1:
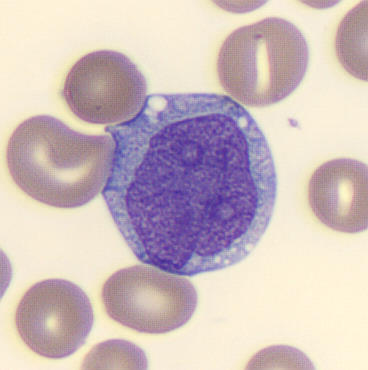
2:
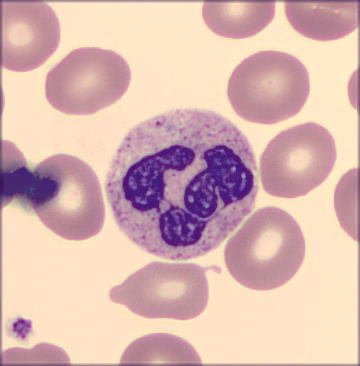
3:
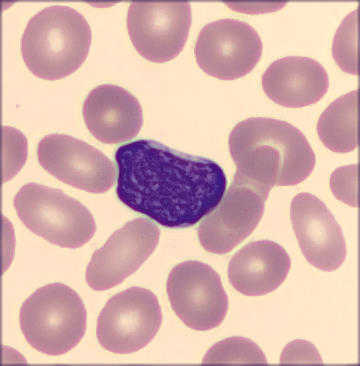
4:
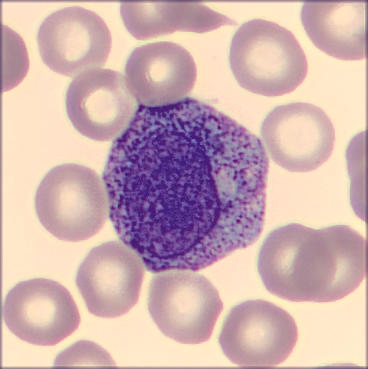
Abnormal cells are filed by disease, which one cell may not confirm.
Stained blood films; one typed cell per picture, not always from one patient.
1: monoblast
2: neutrophil
3: lymphoblast
4: promyelocyte